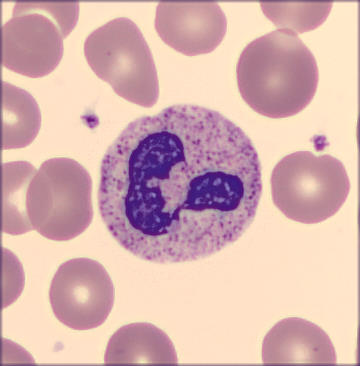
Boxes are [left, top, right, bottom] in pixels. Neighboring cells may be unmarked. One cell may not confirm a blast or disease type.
Stained blood film.
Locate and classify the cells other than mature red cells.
Neutrophil: [96, 102, 261, 266]